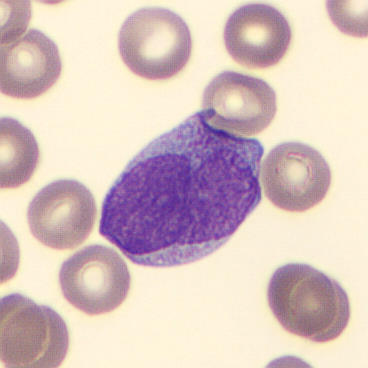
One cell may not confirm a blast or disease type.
Peripheral blood smear.
The cell is an acute promyelocytic leukemia (AML-M3) cell.